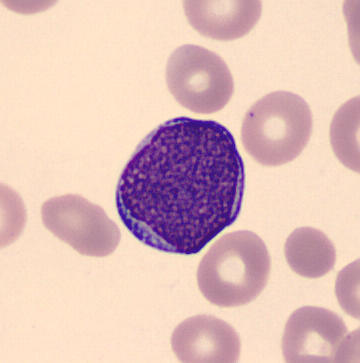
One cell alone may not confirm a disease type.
Peripheral blood smear.
The cell is a lymphoblast.